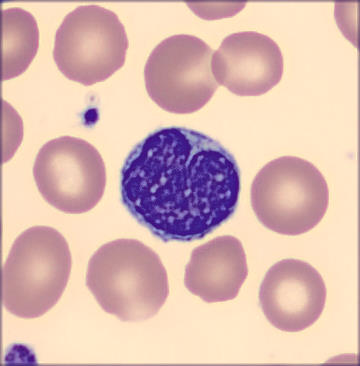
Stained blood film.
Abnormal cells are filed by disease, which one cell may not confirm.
Classified as a follicular lymphoma cell.